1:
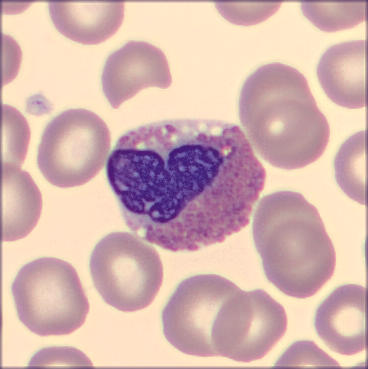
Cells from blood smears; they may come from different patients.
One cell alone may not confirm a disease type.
Eosinophil.
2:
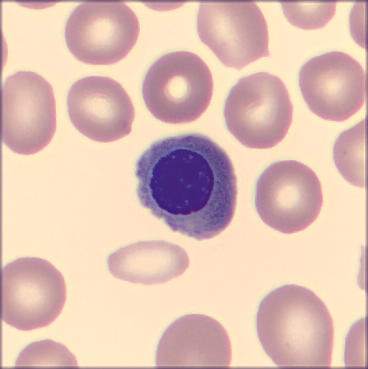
Erythroblast.
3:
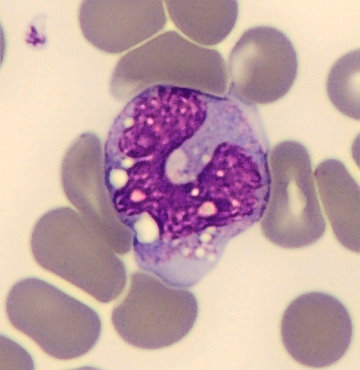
Monocyte.
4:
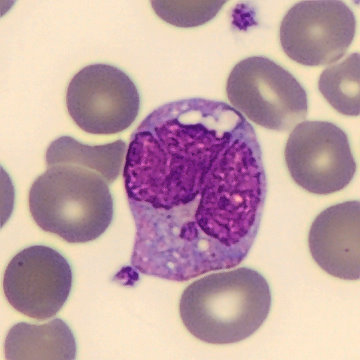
Monocyte.
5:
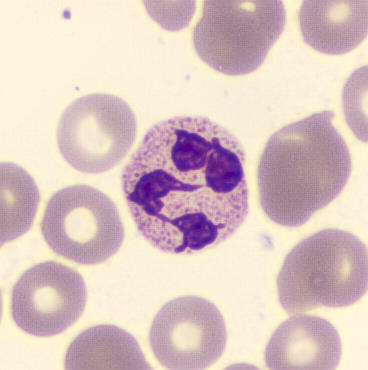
Neutrophil.
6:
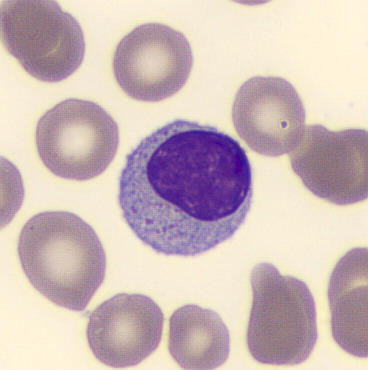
Large granular lymphocyte.